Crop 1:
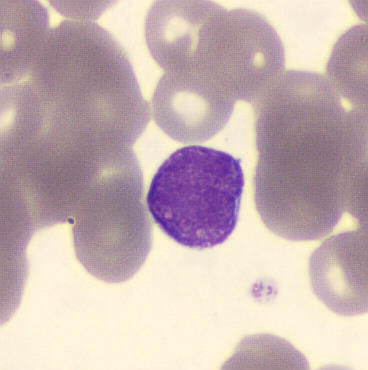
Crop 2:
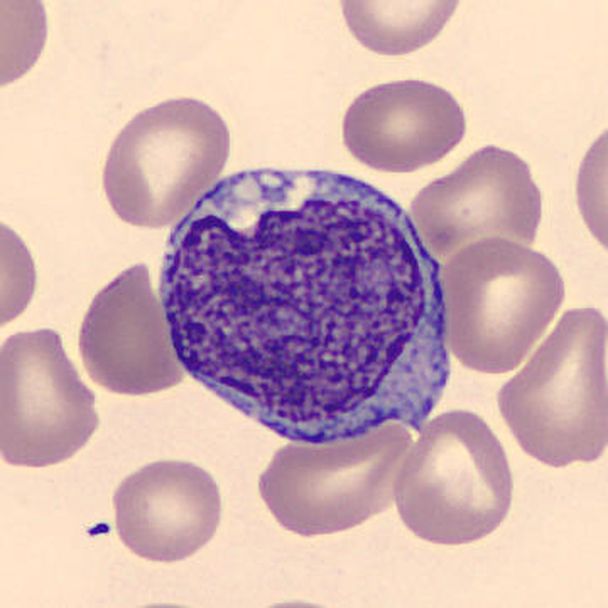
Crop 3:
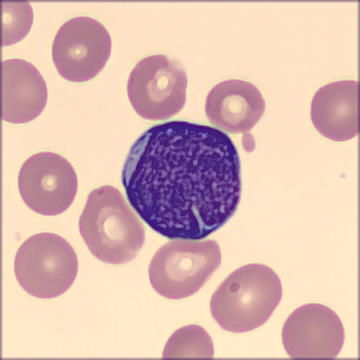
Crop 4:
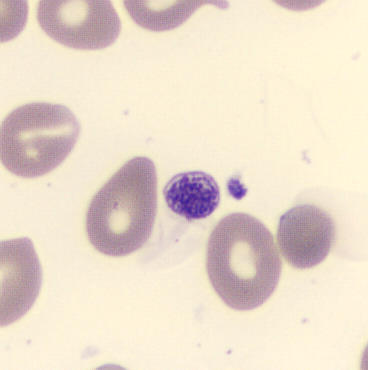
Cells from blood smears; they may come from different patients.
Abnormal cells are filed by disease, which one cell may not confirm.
Crop 1: Sézary cell
Crop 2: monoblast
Crop 3: lymphoblast
Crop 4: giant platelet